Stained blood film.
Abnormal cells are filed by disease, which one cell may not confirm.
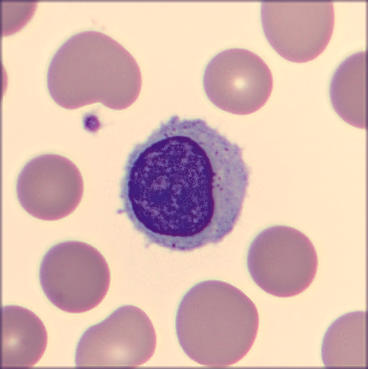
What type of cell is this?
Lymphocyte.